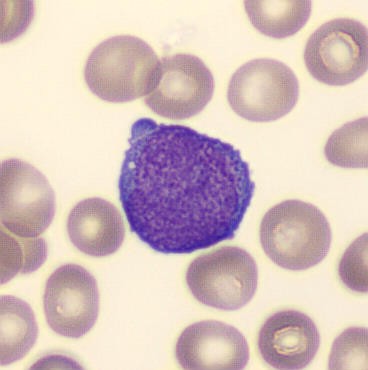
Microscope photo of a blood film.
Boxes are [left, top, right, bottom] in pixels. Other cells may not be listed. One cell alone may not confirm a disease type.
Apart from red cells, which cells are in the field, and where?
Acute promyelocytic leukemia (AML-M3) cell: [113, 117, 258, 258]